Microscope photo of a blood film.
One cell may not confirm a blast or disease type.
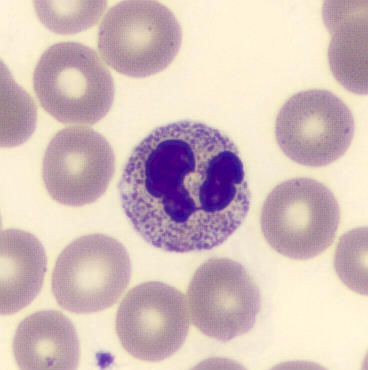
Neutrophil.